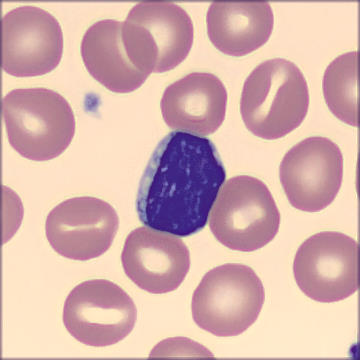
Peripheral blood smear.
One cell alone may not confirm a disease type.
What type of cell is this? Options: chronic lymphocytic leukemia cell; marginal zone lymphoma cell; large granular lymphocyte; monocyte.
This is a chronic lymphocytic leukemia cell.